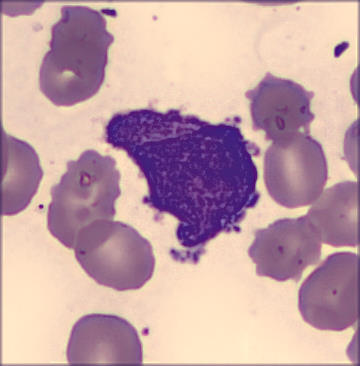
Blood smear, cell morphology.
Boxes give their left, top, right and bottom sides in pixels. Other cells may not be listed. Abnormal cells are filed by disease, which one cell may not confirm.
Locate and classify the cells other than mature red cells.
Acute promyelocytic leukemia (AML-M3) cell: left=104, top=104, right=258, bottom=250